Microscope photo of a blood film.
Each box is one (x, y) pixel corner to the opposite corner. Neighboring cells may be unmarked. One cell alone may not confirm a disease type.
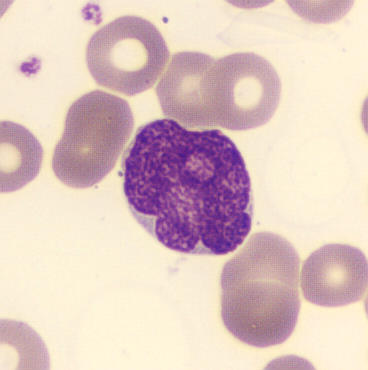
Myeloblast or undifferentiated blast (labeled differently on repeated readings): (121, 117) to (256, 259)